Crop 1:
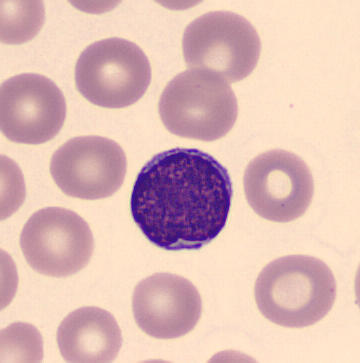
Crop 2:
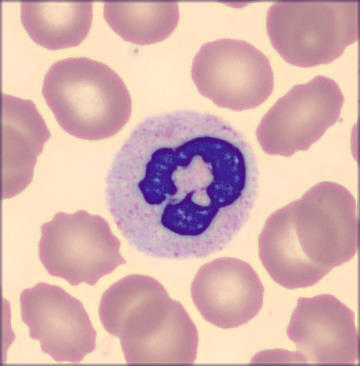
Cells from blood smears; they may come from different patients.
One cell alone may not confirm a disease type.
Crop 1: chronic lymphocytic leukemia cell
Crop 2: neutrophil